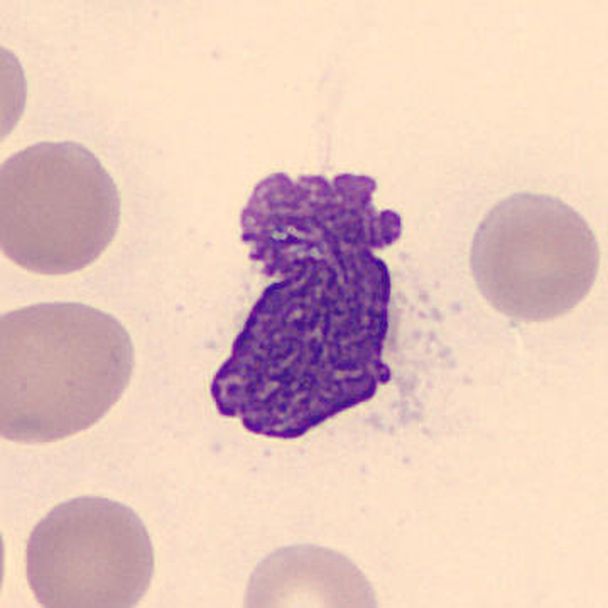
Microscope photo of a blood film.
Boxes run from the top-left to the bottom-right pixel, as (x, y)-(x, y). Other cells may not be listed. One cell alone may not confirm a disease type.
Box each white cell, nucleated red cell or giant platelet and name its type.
Lysed cell: (208, 170)-(409, 448)